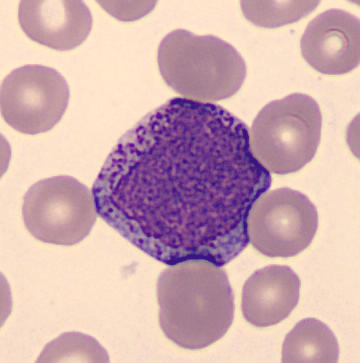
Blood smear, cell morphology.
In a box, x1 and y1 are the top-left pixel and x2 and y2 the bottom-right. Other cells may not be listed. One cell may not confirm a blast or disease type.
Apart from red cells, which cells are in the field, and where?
Promyelocyte: x1=89 y1=96 x2=270 y2=270